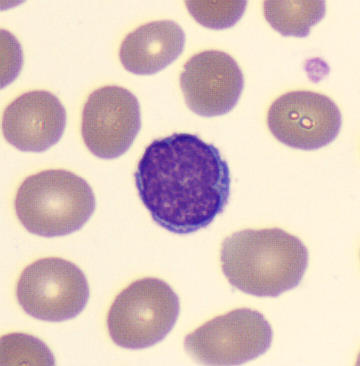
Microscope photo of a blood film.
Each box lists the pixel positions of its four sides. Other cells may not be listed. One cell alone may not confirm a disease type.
Lymphocyte: left=131, top=128, right=234, bottom=237